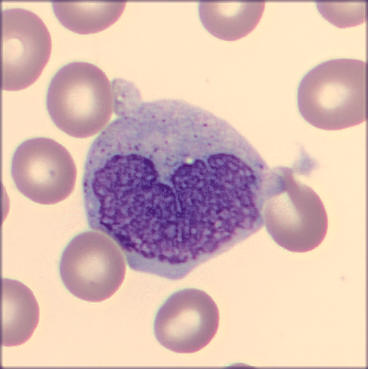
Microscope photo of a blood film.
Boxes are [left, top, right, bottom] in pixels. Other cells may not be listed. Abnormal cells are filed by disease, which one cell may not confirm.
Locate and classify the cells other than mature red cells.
Monocyte: [79, 98, 268, 280]